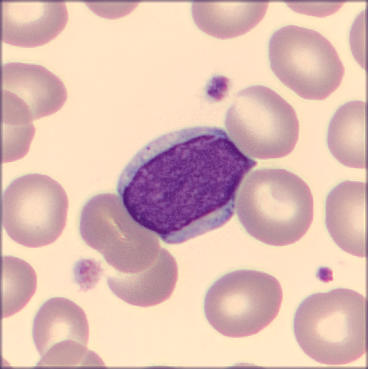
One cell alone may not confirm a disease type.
Microscope photo of a blood film.
This is a lymphocyte.